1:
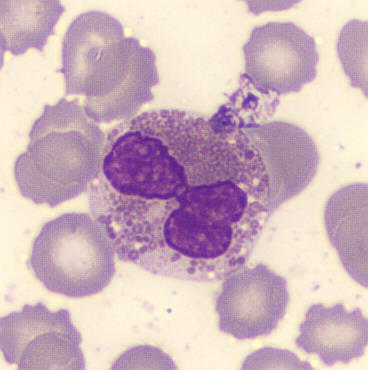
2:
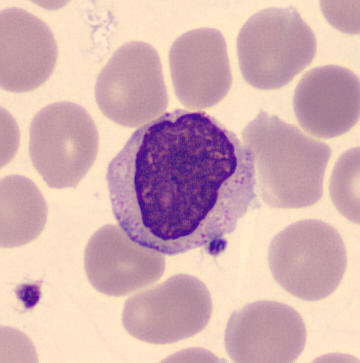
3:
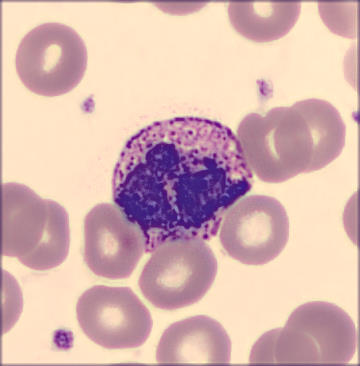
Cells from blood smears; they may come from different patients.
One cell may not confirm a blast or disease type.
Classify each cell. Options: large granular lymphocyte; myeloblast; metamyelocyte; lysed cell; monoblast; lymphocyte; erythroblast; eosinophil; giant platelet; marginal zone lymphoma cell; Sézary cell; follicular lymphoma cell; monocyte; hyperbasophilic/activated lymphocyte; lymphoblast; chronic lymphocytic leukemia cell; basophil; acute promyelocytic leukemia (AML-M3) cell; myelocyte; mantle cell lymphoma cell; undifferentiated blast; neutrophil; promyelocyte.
1: eosinophil
2: large granular lymphocyte
3: basophil